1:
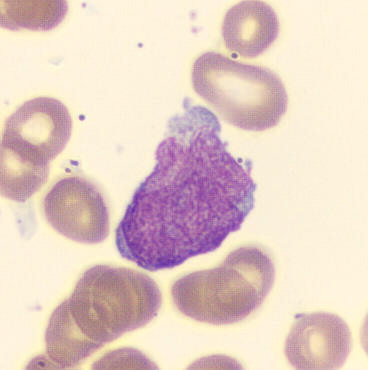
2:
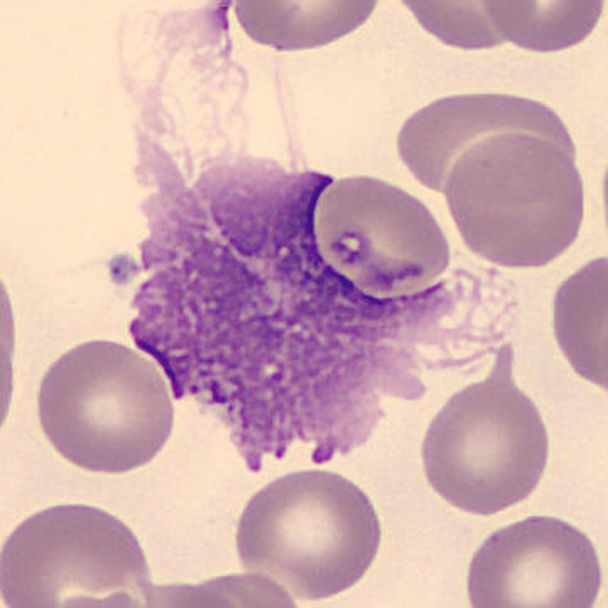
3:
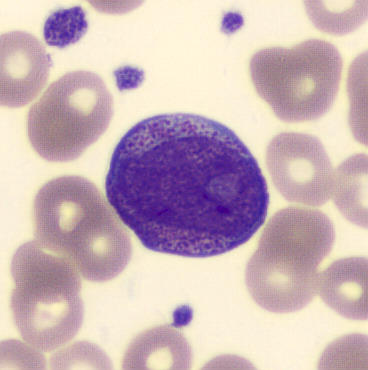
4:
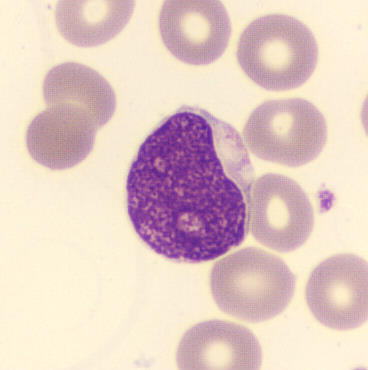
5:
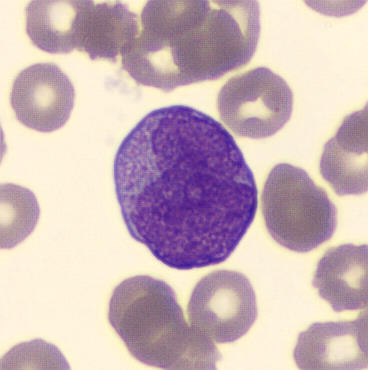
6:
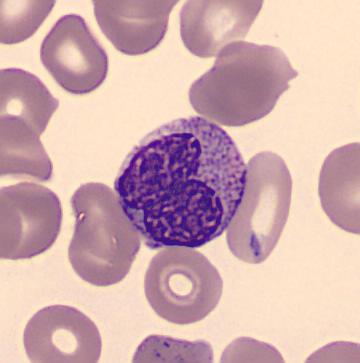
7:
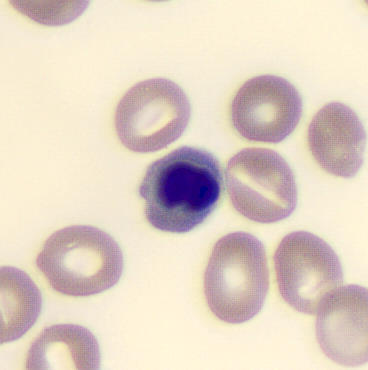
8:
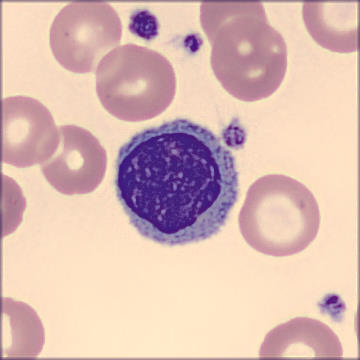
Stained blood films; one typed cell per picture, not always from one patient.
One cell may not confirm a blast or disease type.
1: acute promyelocytic leukemia (AML-M3) cell
2: lysed cell
3: promyelocyte
4: myeloblast
5: acute promyelocytic leukemia (AML-M3) cell
6: metamyelocyte
7: erythroblast
8: large granular lymphocyte